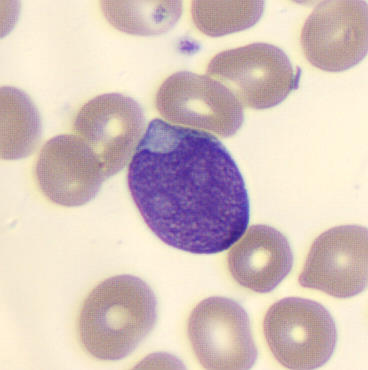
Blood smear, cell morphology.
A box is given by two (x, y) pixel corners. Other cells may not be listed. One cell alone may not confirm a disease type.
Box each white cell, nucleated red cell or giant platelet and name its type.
Myeloblast: (124, 117)-(254, 259)